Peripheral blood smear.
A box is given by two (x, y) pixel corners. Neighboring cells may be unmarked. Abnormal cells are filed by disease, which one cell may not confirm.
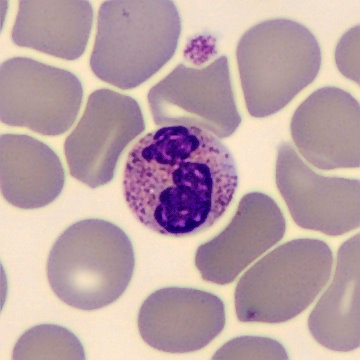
Neutrophil: (120, 120)-(241, 237)